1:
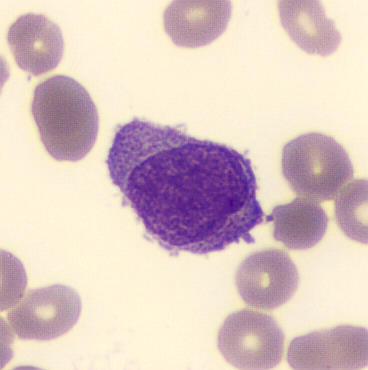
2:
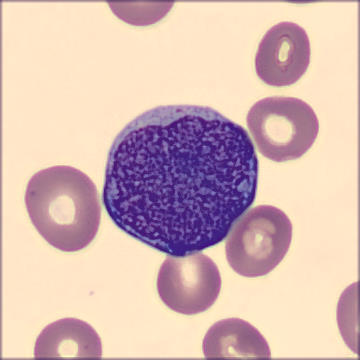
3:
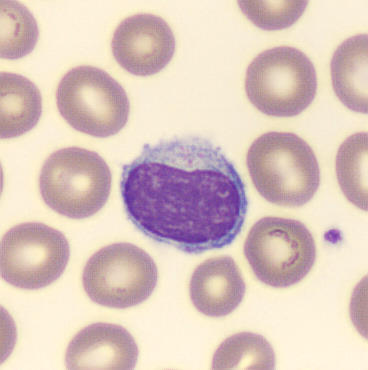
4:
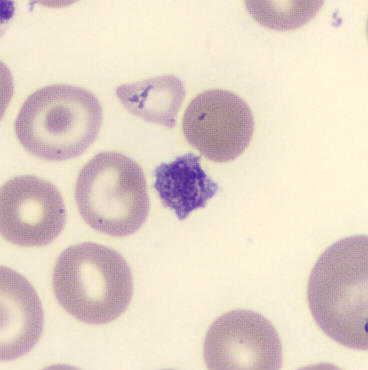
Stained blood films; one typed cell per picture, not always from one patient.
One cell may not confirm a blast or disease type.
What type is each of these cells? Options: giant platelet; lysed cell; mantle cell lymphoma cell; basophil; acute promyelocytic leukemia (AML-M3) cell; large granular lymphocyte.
1: acute promyelocytic leukemia (AML-M3) cell
2: acute promyelocytic leukemia (AML-M3) cell
3: large granular lymphocyte
4: giant platelet